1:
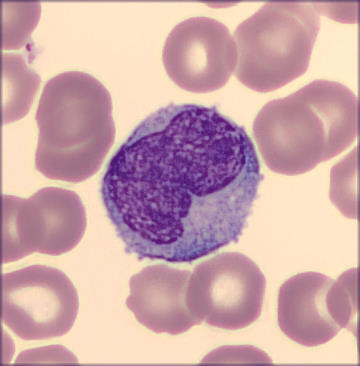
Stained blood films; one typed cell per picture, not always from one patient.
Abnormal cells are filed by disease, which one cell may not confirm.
Monocyte.
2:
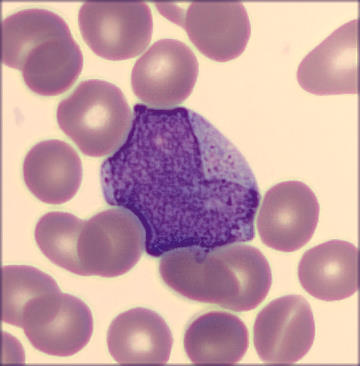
Myeloblast.
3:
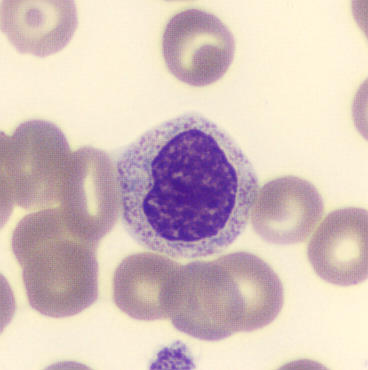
Myelocyte.
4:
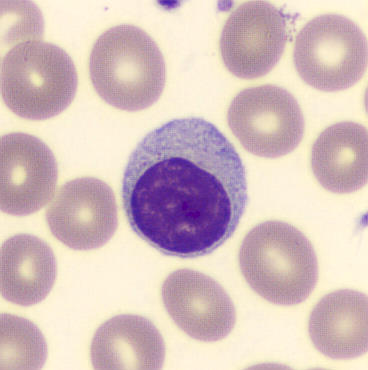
Lymphocyte.